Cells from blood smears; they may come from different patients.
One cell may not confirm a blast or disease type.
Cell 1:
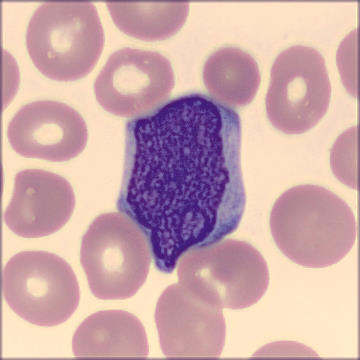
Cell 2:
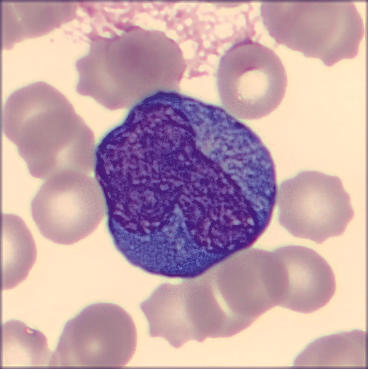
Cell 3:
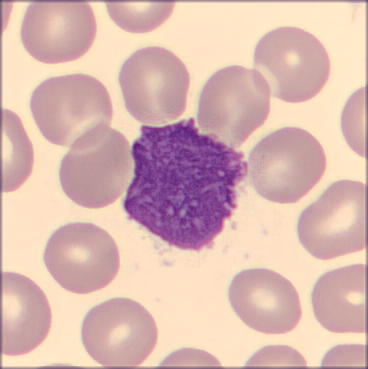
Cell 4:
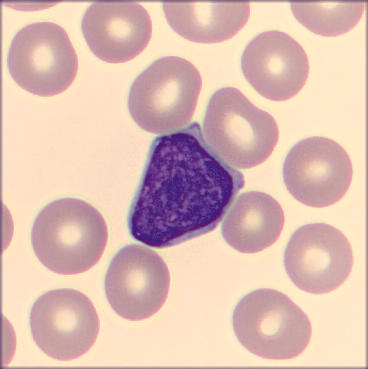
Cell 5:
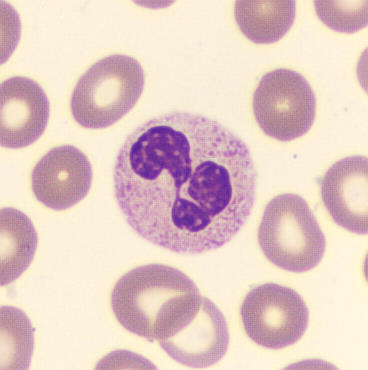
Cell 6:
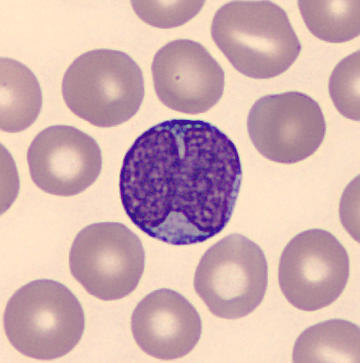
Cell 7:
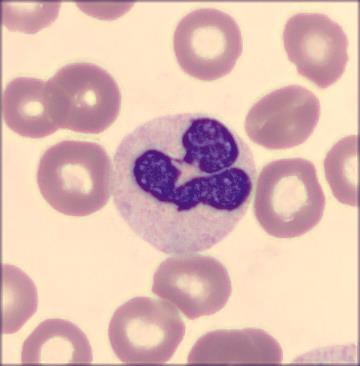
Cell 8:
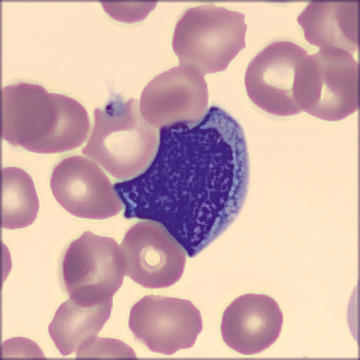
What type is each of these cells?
Cell 1: undifferentiated blast
Cell 2: hyperbasophilic/activated lymphocyte
Cell 3: lysed cell
Cell 4: chronic lymphocytic leukemia cell
Cell 5: neutrophil
Cell 6: lymphoblast
Cell 7: neutrophil
Cell 8: lymphoblast